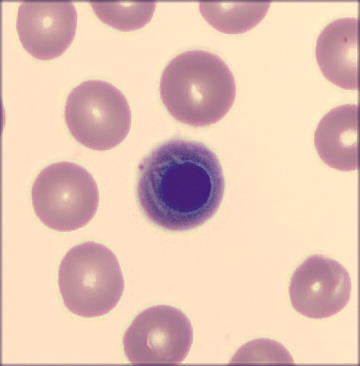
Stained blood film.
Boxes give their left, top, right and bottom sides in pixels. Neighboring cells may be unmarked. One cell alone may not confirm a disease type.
left=136, top=138, right=226, bottom=231: erythroblast